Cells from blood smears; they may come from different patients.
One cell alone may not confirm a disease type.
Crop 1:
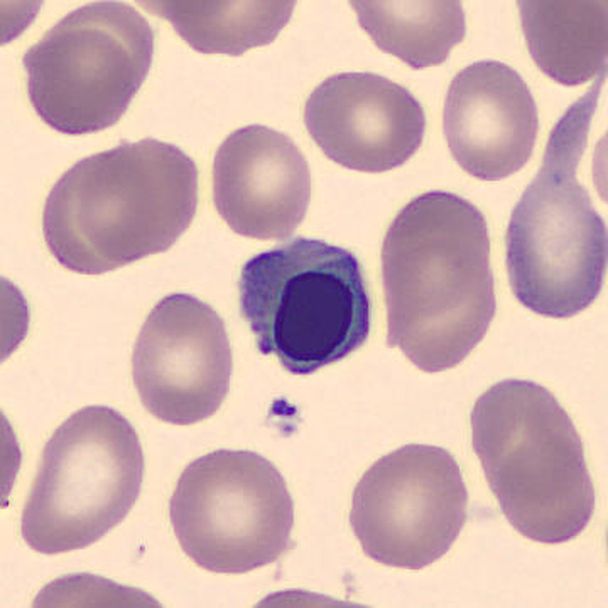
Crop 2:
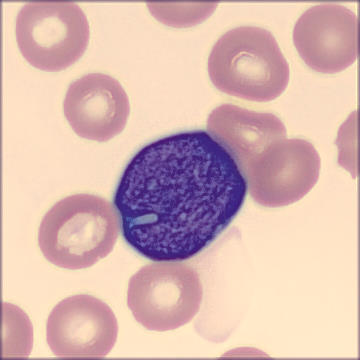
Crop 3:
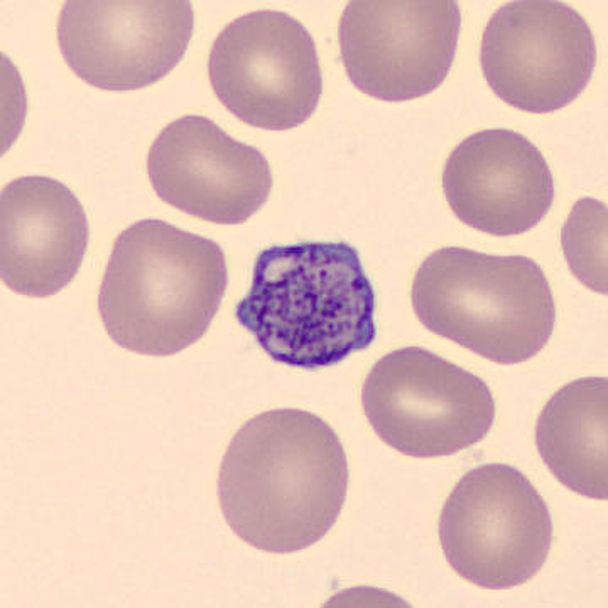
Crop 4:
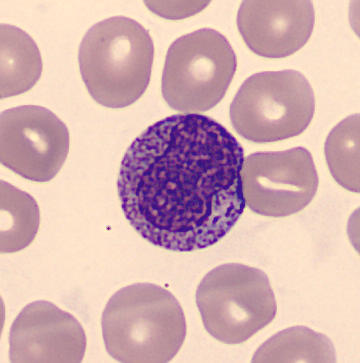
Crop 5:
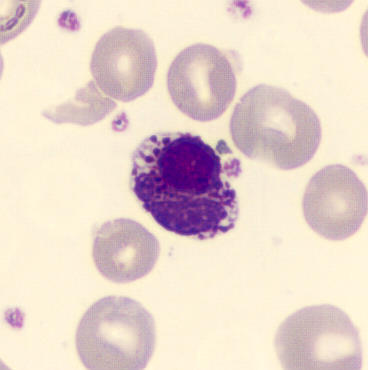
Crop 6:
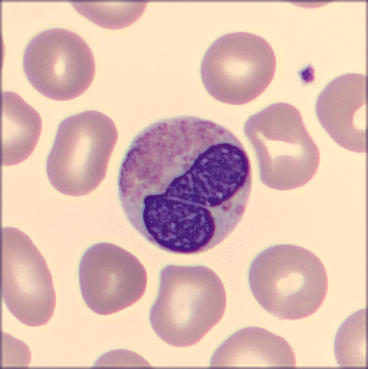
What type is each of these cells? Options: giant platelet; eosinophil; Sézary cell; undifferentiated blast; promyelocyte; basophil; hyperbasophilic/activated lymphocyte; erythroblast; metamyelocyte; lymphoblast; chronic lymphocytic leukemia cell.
Crop 1: erythroblast
Crop 2: undifferentiated blast
Crop 3: giant platelet
Crop 4: metamyelocyte
Crop 5: basophil
Crop 6: eosinophil